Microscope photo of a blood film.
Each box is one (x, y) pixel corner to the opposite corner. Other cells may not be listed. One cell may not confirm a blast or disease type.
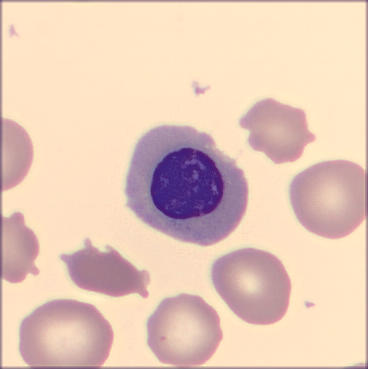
Erythroblast: (124, 122) to (248, 247)